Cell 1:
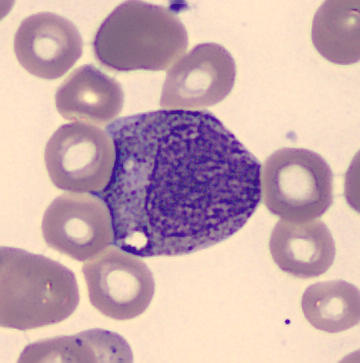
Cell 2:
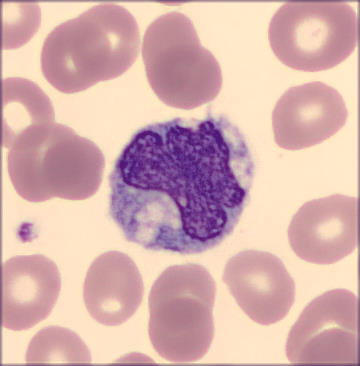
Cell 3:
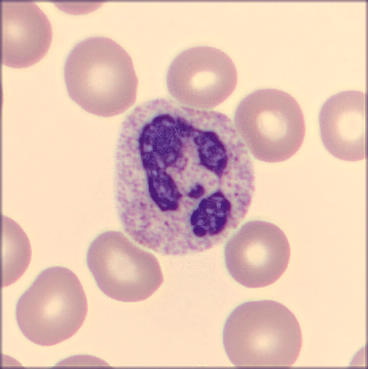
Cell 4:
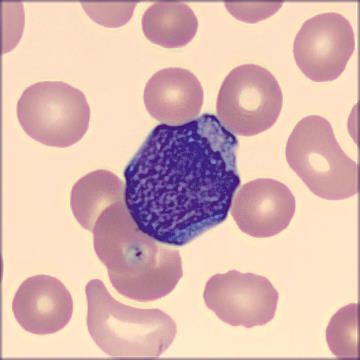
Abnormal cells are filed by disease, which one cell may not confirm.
Stained blood films; one typed cell per picture, not always from one patient.
Cell 1: myelocyte
Cell 2: monocyte
Cell 3: neutrophil
Cell 4: lymphoblast